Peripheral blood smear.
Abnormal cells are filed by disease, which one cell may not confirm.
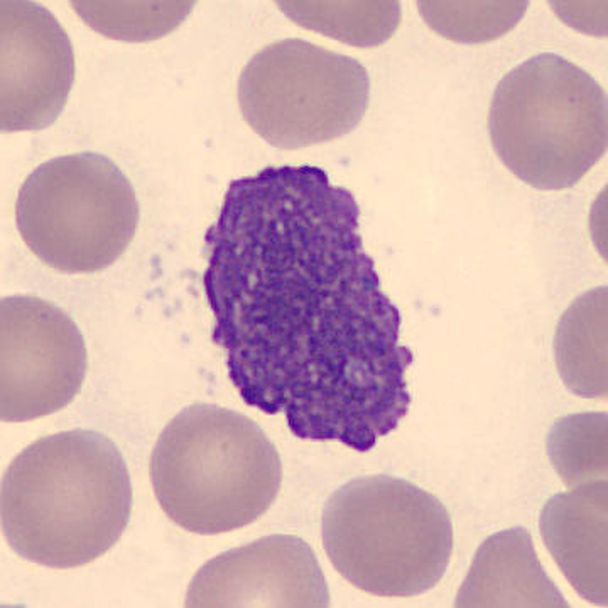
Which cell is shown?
The cell is a lysed cell.